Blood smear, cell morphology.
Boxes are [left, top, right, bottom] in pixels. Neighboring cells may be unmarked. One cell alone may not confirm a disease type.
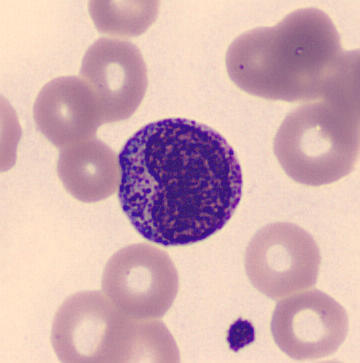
[114, 116, 244, 248]: metamyelocyte